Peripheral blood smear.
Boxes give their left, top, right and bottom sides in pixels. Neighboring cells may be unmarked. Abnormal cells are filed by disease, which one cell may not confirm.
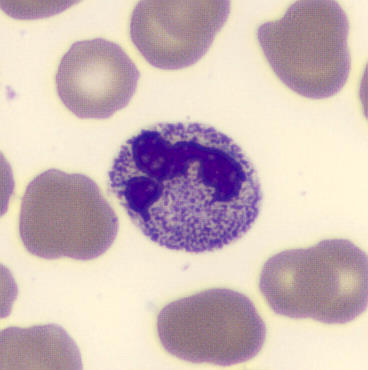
Neutrophil: left=106, top=117, right=265, bottom=257